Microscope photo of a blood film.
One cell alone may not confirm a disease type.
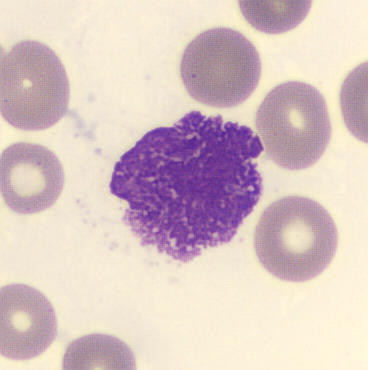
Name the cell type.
Lysed cell.